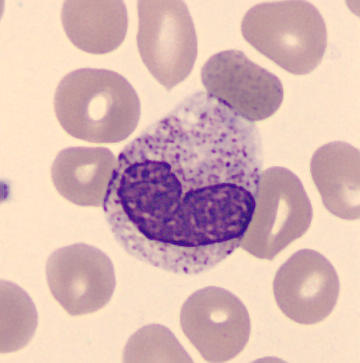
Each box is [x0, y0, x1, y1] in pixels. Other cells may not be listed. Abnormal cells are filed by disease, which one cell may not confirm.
Microscope photo of a blood film.
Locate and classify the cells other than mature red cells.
Metamyelocyte: [99, 89, 263, 277]